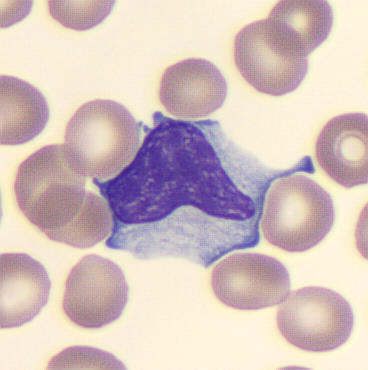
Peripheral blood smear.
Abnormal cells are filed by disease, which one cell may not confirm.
Cell type: hyperbasophilic/activated lymphocyte.